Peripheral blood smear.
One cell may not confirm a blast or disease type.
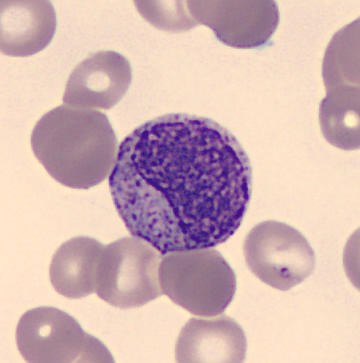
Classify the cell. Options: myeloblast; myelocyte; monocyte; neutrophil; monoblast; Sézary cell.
The cell is a myelocyte.